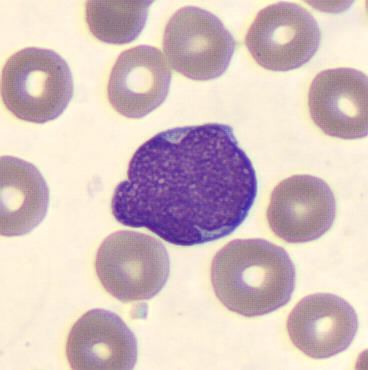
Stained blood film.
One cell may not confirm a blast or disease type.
The cell is an undifferentiated blast.